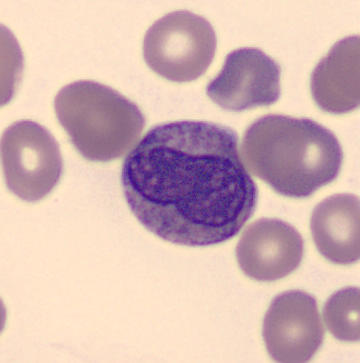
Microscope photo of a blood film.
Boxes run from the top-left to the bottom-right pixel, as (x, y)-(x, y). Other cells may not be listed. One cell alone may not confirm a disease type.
(119, 117)-(258, 250): metamyelocyte